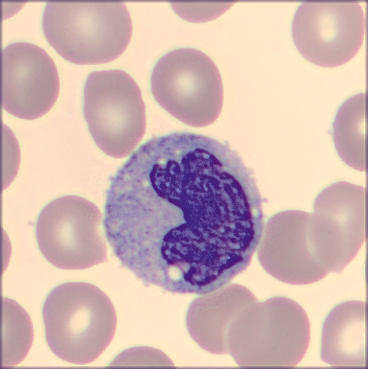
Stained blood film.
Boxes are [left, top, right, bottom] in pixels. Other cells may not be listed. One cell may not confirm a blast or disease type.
Monocyte: [100, 130, 264, 296]